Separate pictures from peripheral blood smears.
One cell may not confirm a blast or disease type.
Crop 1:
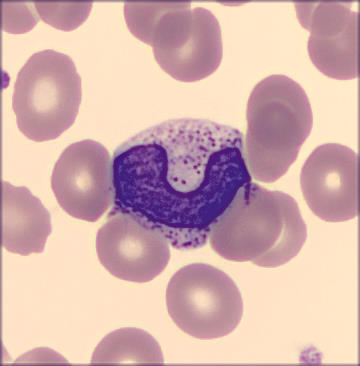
Metamyelocyte.
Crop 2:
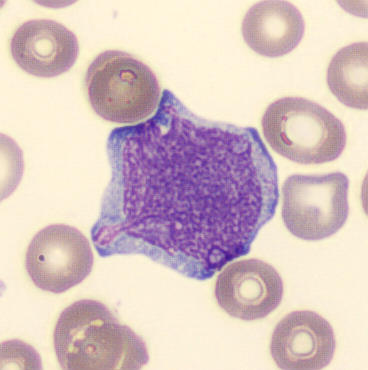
Undifferentiated blast.
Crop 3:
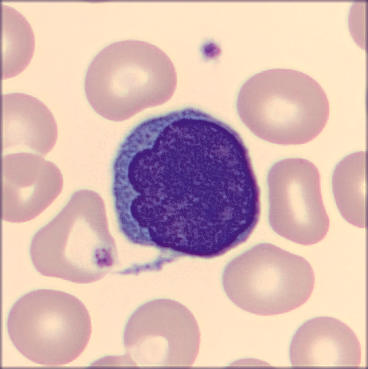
Sézary cell.